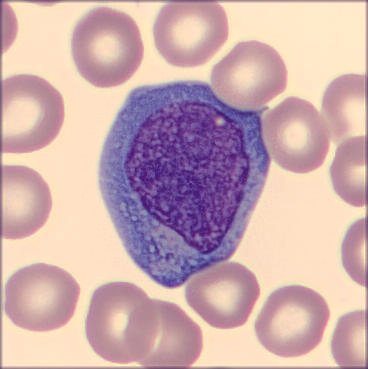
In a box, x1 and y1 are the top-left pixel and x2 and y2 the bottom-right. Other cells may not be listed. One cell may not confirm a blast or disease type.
Microscope photo of a blood film.
Hyperbasophilic/activated lymphocyte: x1=94 y1=78 x2=270 y2=288